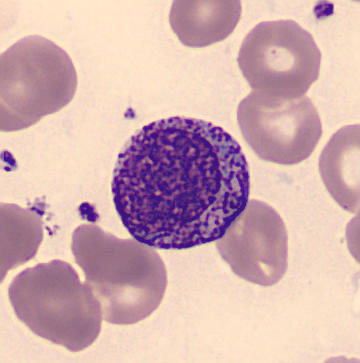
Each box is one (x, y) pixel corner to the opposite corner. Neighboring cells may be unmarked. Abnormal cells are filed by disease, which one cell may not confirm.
Stained blood film.
Myelocyte: (108, 114) to (250, 252)